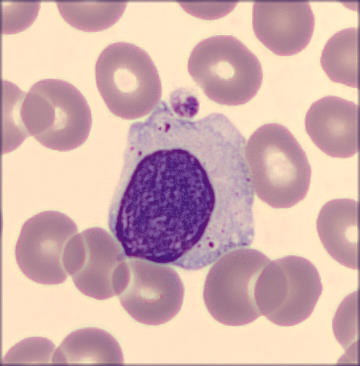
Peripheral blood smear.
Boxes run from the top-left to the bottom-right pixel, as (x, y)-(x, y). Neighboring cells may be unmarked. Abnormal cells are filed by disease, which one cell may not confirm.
(108, 98)-(254, 273): large granular lymphocyte